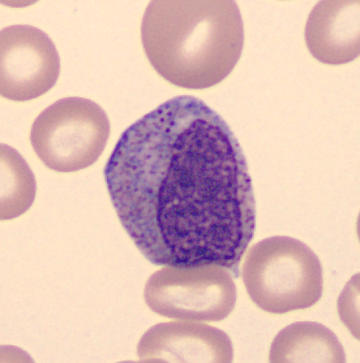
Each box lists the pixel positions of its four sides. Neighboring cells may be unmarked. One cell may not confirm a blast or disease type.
Peripheral blood smear.
Myelocyte: left=101, top=95, right=258, bottom=274